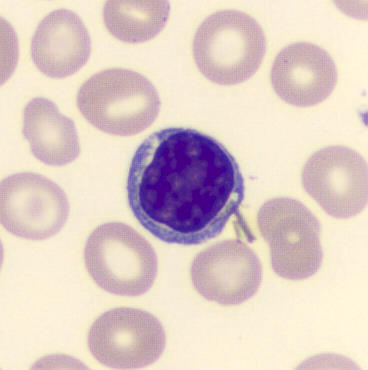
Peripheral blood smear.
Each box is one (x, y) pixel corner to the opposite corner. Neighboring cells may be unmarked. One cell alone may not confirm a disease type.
Lymphocyte: (124, 123) to (245, 247)